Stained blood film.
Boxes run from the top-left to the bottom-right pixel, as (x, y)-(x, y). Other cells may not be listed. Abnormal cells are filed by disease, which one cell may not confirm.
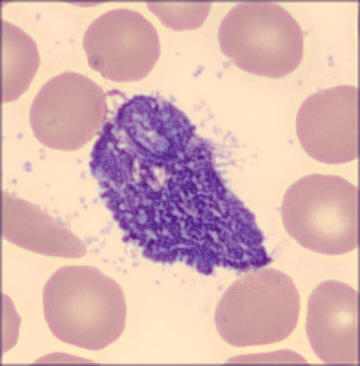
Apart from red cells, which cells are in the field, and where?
Lysed cell: (88, 88)-(265, 275)